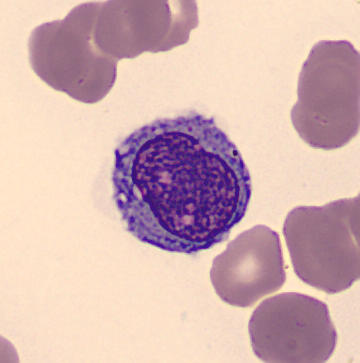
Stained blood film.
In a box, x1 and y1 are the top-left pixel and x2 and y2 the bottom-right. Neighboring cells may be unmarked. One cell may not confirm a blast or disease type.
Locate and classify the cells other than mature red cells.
Monoblast: x1=109 y1=109 x2=253 y2=257